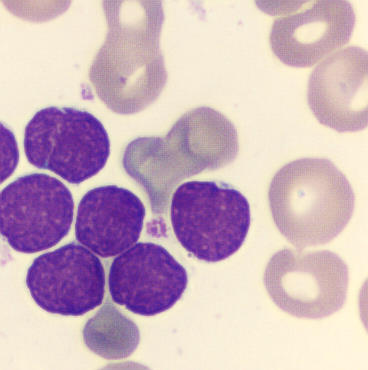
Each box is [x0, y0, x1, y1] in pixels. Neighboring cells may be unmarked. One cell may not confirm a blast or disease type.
Stained blood film.
Follicular lymphoma cell: [21, 105, 111, 183]
Follicular lymphoma cell: [76, 182, 144, 256]
Follicular lymphoma cell: [168, 178, 254, 262]
3 cells are marked: follicular lymphoma cell (3).